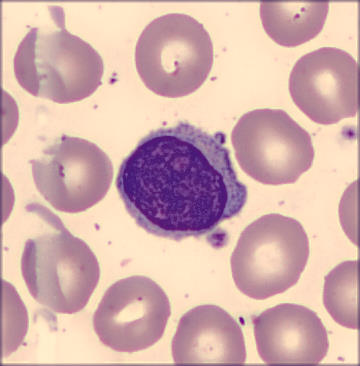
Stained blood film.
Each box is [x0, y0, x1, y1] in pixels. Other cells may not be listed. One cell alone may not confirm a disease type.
Large granular lymphocyte: [116, 121, 245, 243]